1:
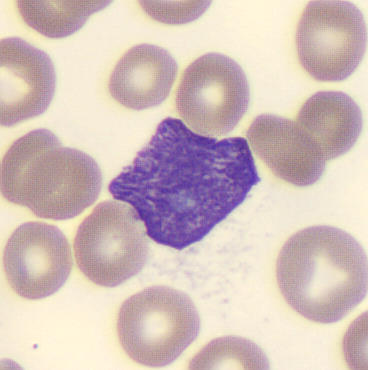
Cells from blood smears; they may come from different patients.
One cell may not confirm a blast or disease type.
Lysed cell.
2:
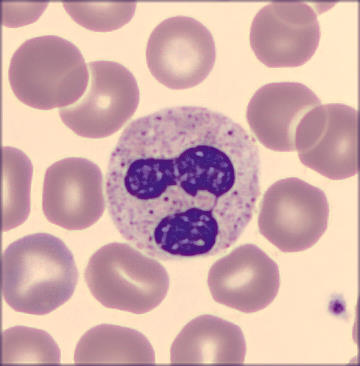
Neutrophil.
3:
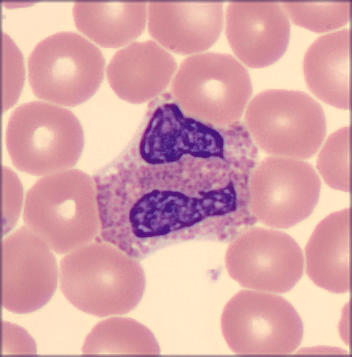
Eosinophil.
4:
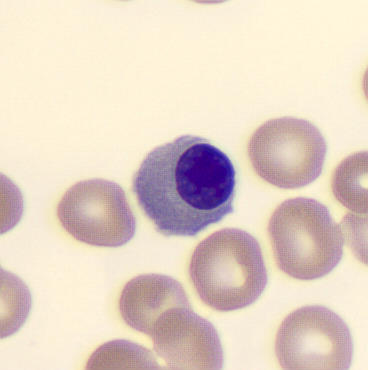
Erythroblast.